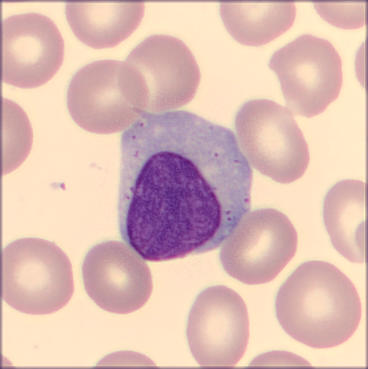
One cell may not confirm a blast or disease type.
Peripheral blood smear.
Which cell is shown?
The cell is a large granular lymphocyte.